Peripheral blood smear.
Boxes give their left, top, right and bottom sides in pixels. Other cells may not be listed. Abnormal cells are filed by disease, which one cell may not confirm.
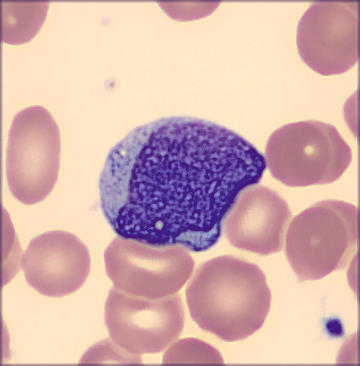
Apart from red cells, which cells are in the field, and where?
Myeloblast: left=93, top=114, right=263, bottom=256